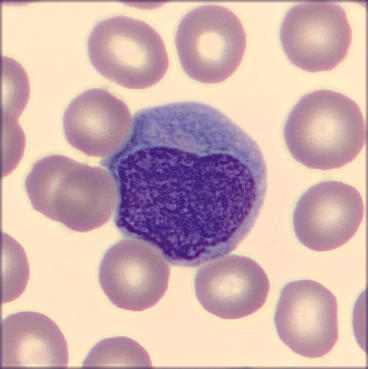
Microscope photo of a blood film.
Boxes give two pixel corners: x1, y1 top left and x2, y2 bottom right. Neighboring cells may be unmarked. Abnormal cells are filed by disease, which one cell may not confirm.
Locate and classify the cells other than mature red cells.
Monoblast: x1=103 y1=102 x2=269 y2=268